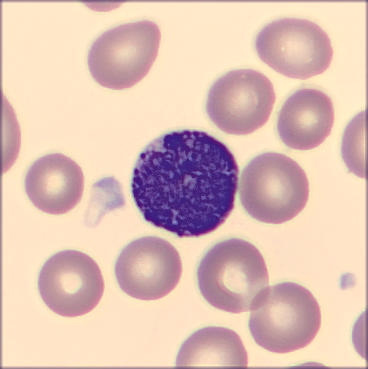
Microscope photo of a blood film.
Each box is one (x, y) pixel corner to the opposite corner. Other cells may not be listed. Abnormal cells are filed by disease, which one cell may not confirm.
Basophil: (129, 125) to (240, 239)